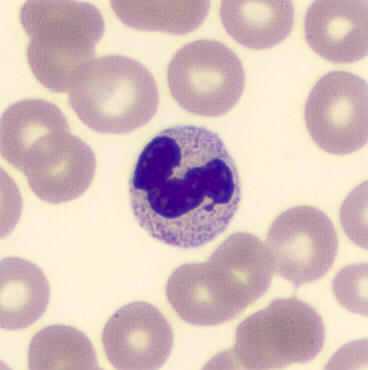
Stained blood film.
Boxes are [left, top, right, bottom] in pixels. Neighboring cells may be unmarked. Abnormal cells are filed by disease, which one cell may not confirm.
Neutrophil: [128, 122, 243, 250]